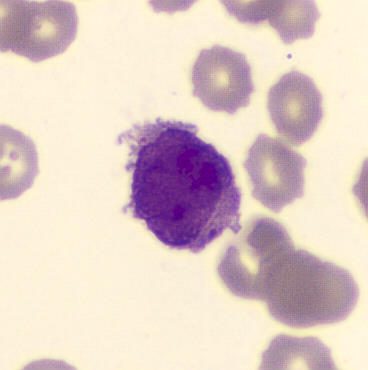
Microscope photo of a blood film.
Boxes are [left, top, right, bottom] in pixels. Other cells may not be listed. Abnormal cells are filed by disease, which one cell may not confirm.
Acute promyelocytic leukemia (AML-M3) cell: [123, 118, 242, 254]